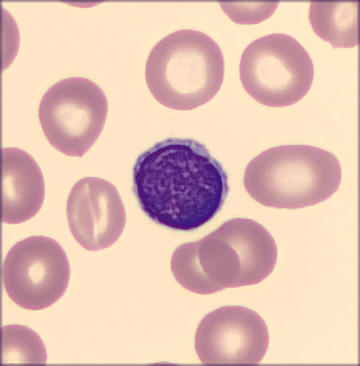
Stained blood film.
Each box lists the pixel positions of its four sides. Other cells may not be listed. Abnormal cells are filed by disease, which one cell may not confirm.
Chronic lymphocytic leukemia cell: left=130, top=135, right=228, bottom=231